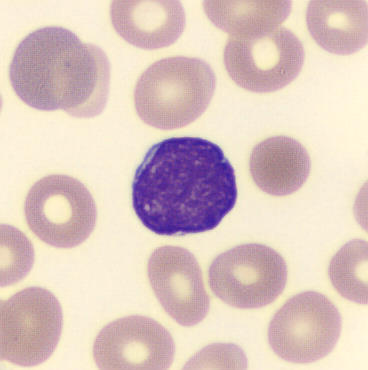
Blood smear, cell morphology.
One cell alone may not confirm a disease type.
This is a mantle cell lymphoma cell.